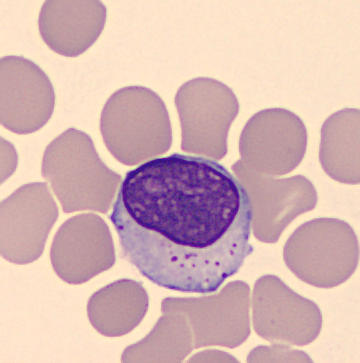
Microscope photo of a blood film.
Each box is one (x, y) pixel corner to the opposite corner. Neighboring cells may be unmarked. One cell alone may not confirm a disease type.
(109, 152) to (253, 297): large granular lymphocyte